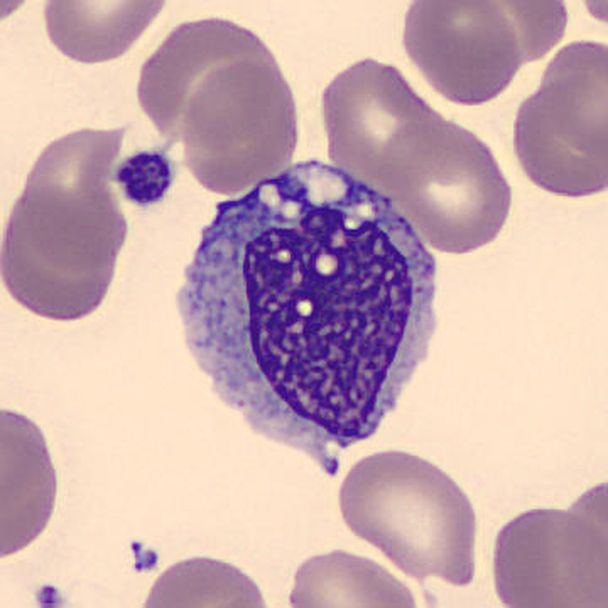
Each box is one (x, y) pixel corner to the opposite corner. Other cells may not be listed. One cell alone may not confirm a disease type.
Peripheral blood smear.
Monocyte: (176, 159) to (441, 469)